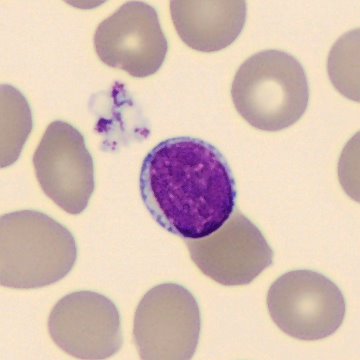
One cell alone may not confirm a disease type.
Blood smear, cell morphology.
Classified as a chronic lymphocytic leukemia cell.